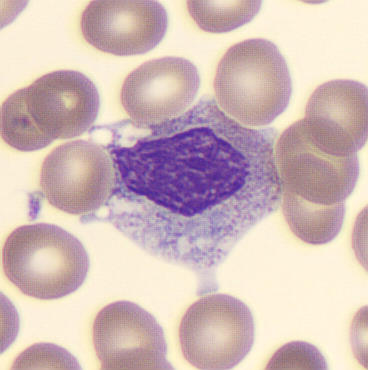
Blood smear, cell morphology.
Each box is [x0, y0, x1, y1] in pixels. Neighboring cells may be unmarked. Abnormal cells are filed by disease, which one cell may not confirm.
Myelocyte: [104, 98, 280, 279]